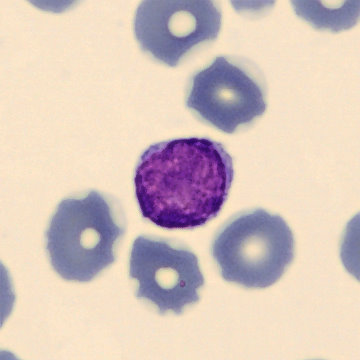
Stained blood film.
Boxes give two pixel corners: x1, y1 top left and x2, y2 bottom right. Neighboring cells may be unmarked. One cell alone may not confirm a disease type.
Chronic lymphocytic leukemia cell: x1=131 y1=133 x2=235 y2=232